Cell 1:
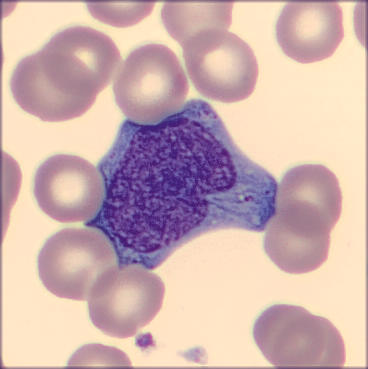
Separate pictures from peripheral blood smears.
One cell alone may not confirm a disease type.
Hyperbasophilic/activated lymphocyte.
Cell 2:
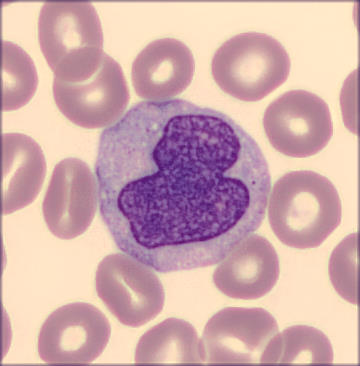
Monocyte.
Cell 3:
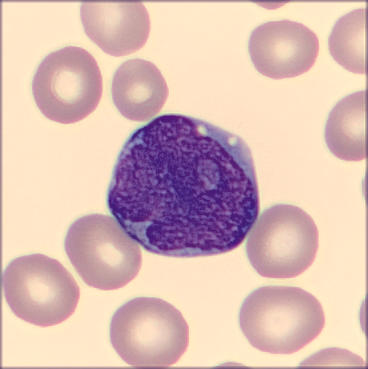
Lymphoblast.